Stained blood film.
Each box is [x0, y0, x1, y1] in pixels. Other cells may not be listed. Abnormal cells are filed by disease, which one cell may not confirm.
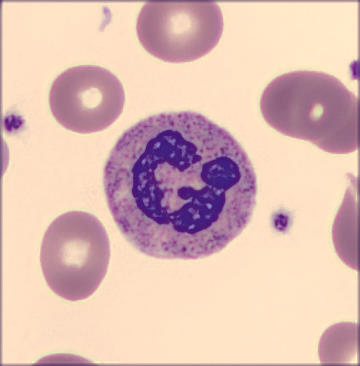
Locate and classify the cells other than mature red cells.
Neutrophil: [101, 108, 257, 261]